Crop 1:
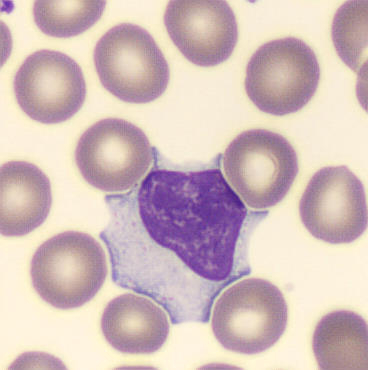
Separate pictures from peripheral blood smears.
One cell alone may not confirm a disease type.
Hyperbasophilic/activated lymphocyte.
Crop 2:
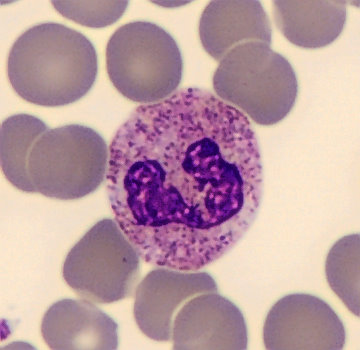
Neutrophil.